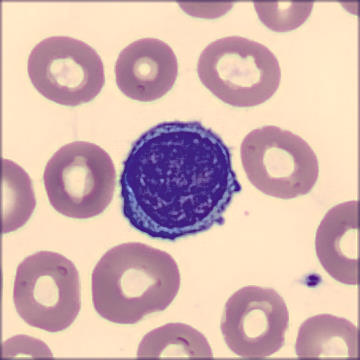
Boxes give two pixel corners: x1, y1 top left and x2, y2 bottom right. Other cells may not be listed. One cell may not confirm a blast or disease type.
Stained blood film.
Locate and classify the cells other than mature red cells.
Lymphocyte: x1=118 y1=117 x2=237 y2=241